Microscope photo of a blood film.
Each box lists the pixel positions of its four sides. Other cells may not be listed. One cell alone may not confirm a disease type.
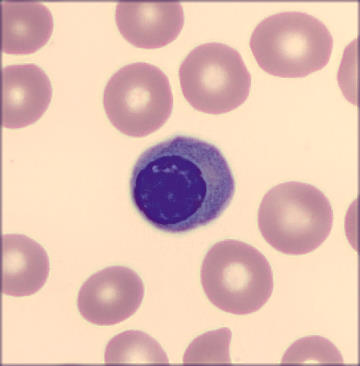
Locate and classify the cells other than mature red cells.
Erythroblast: left=128, top=133, right=235, bottom=235